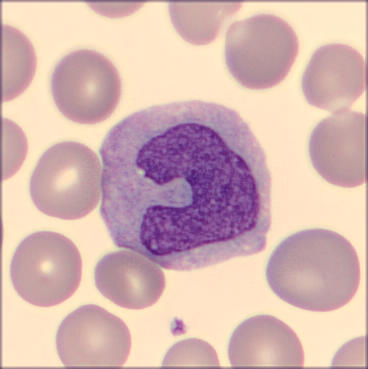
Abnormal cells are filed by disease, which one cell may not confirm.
Microscope photo of a blood film.
The cell is a monocyte.